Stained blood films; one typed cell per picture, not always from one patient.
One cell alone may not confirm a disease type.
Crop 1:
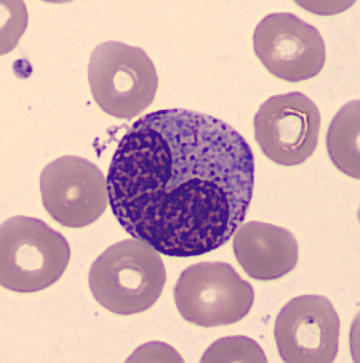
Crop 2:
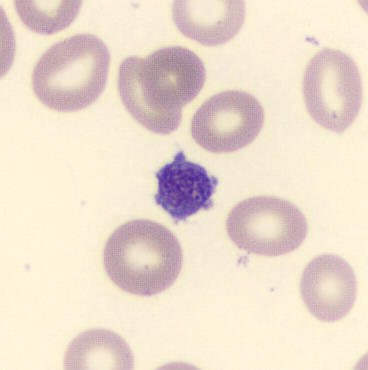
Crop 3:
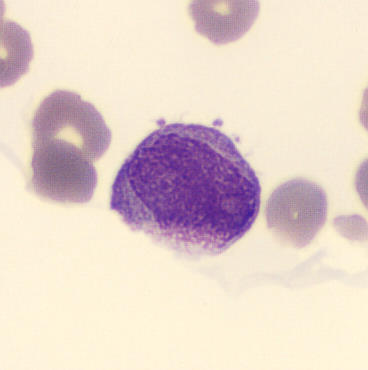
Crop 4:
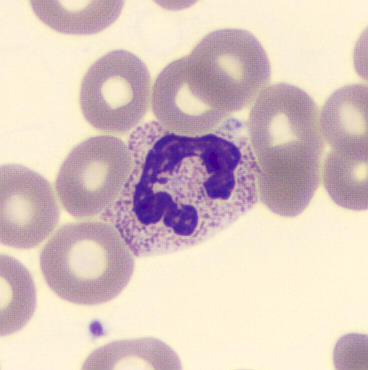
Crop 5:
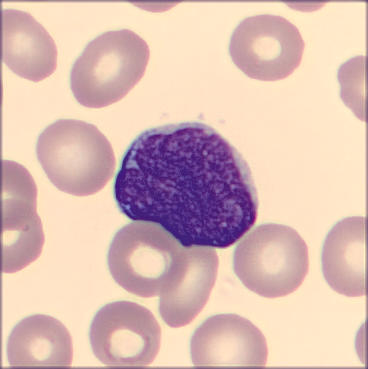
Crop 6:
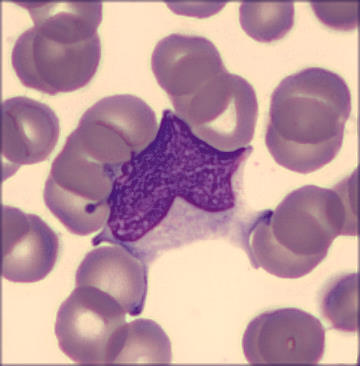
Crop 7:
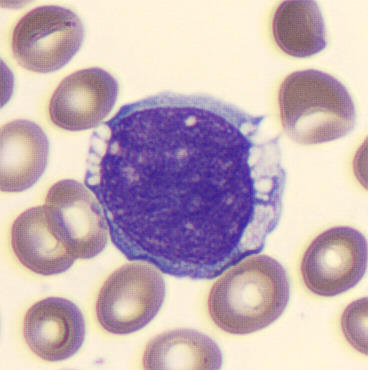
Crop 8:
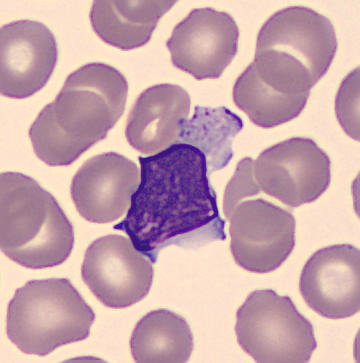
Crop 1: metamyelocyte
Crop 2: giant platelet
Crop 3: acute promyelocytic leukemia (AML-M3) cell
Crop 4: neutrophil
Crop 5: lymphoblast
Crop 6: hyperbasophilic/activated lymphocyte
Crop 7: monoblast
Crop 8: large granular lymphocyte